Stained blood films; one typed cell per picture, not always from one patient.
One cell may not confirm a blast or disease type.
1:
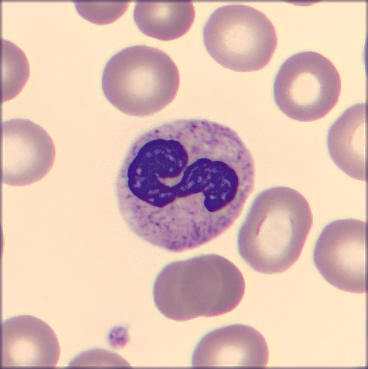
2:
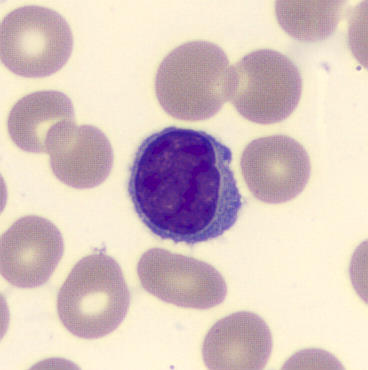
1: neutrophil
2: lymphocyte